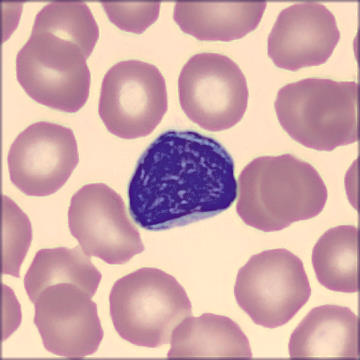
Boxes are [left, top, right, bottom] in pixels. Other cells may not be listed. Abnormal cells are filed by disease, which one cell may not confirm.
Peripheral blood smear.
Chronic lymphocytic leukemia cell: [126, 128, 237, 231]